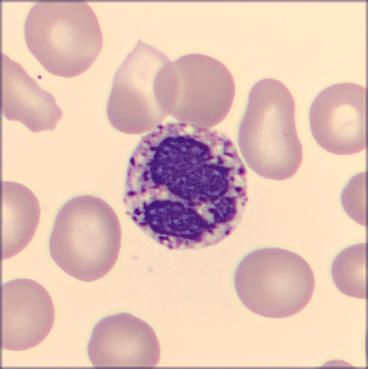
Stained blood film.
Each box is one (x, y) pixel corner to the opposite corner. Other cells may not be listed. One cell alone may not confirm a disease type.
(122, 119) to (248, 251): basophil